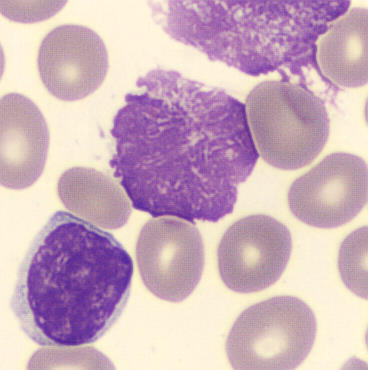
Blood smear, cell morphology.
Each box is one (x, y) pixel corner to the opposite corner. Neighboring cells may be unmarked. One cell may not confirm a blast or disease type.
Lysed cell: (108, 66) to (257, 225)